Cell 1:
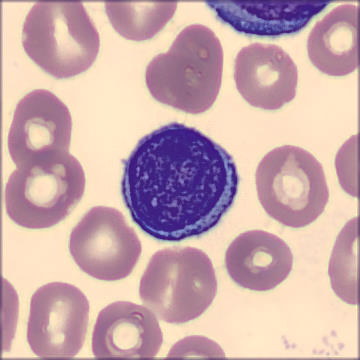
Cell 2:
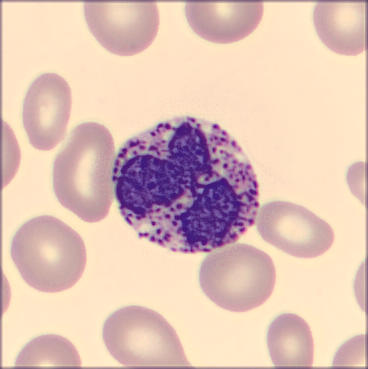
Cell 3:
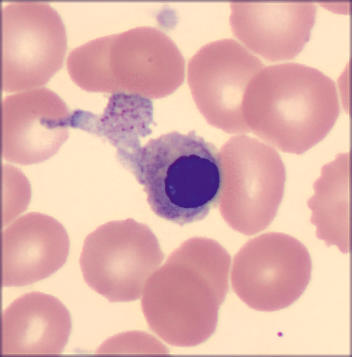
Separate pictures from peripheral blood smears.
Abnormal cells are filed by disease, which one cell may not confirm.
Cell 1: mantle cell lymphoma cell
Cell 2: basophil
Cell 3: erythroblast